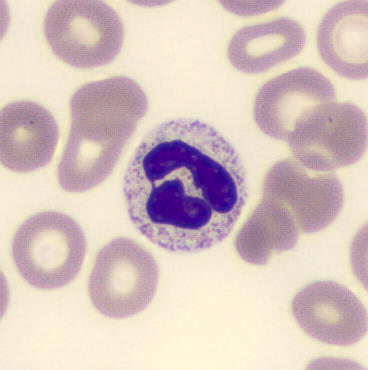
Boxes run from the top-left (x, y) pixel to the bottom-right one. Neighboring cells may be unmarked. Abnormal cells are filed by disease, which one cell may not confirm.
Microscope photo of a blood film.
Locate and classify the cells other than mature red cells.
Neutrophil: (122, 117) to (250, 255)